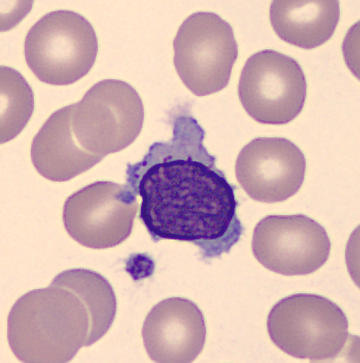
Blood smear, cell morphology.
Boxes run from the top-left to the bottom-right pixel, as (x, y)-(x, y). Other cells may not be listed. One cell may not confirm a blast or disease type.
(124, 106)-(242, 263): large granular lymphocyte